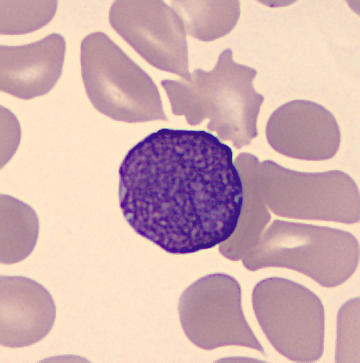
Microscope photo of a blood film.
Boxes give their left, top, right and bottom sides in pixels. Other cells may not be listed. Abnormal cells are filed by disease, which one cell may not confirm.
Myeloblast: left=116, top=127, right=242, bottom=255